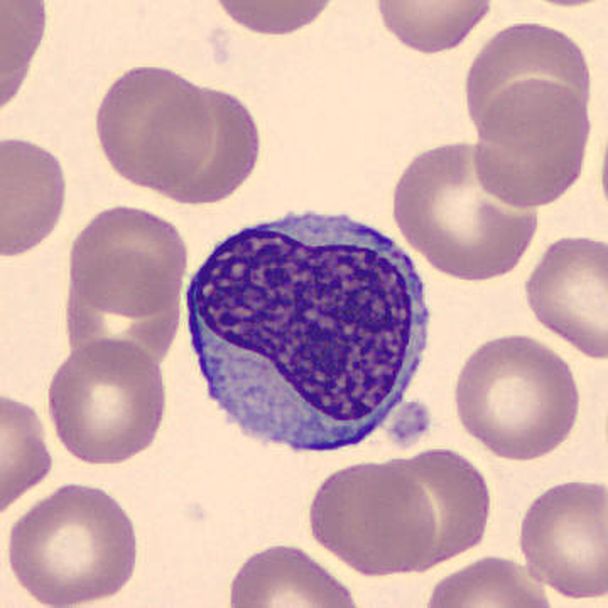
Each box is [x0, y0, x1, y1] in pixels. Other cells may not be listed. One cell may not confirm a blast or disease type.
Stained blood film.
Marginal zone lymphoma cell: [184, 206, 434, 455]